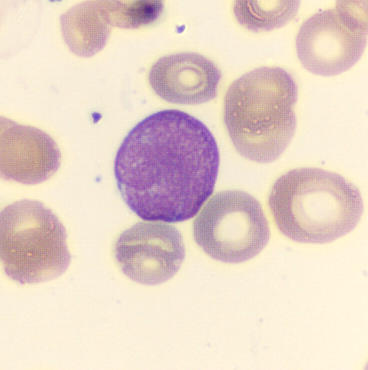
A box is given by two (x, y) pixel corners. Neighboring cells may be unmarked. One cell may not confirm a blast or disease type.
Blood smear, cell morphology.
(112, 104)-(222, 226): lymphoblast